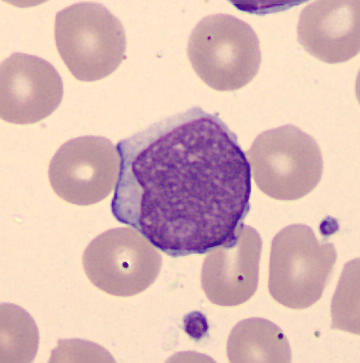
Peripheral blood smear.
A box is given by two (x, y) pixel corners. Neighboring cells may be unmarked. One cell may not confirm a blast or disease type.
(111, 105)-(252, 256): mantle cell lymphoma cell